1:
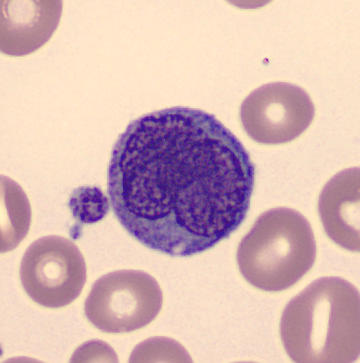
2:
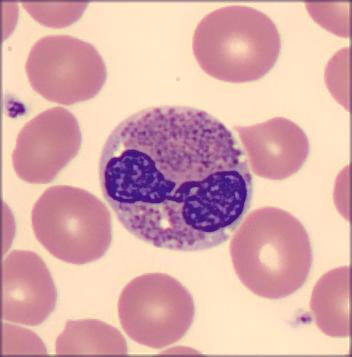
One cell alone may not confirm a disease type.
Stained blood films; one typed cell per picture, not always from one patient.
1: monoblast
2: eosinophil